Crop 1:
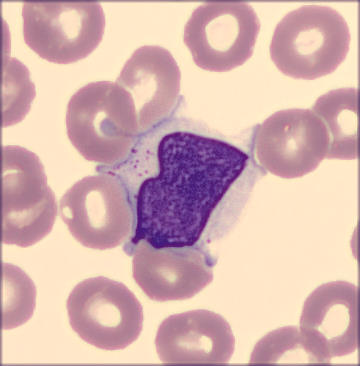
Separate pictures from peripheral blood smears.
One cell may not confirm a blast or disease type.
Large granular lymphocyte.
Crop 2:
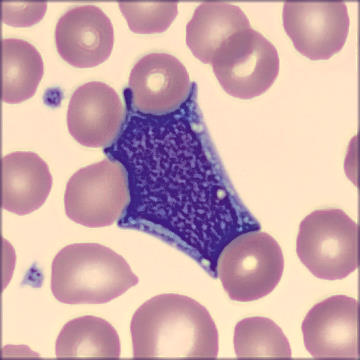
Lymphoblast.
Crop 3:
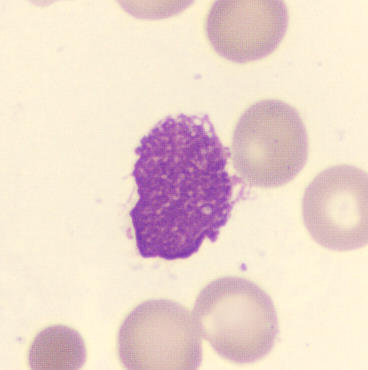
Lysed cell.
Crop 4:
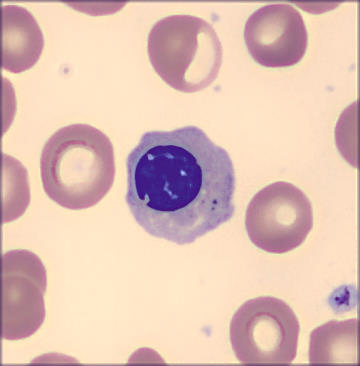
Erythroblast.
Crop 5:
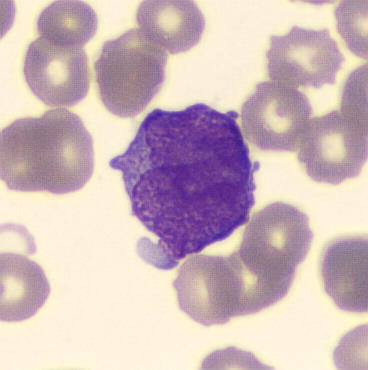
Acute promyelocytic leukemia (AML-M3) cell.
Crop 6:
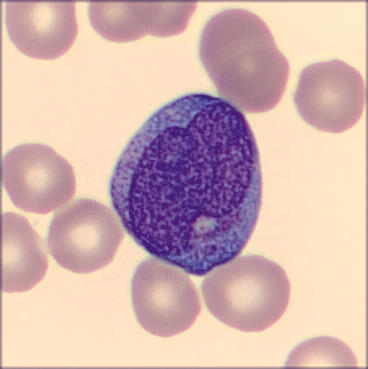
Myeloblast.
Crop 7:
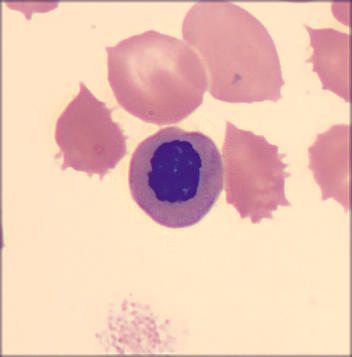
Erythroblast.
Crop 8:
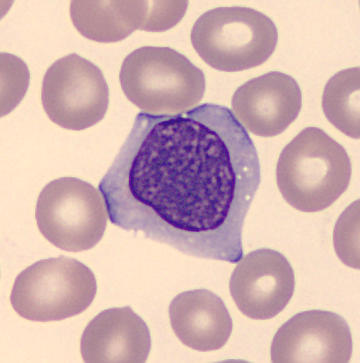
Hyperbasophilic/activated lymphocyte.